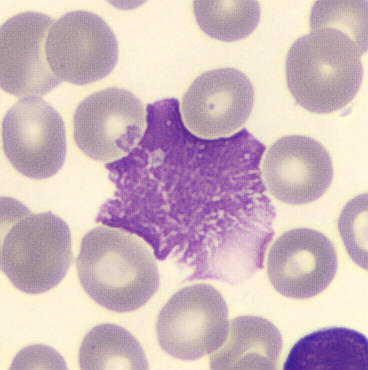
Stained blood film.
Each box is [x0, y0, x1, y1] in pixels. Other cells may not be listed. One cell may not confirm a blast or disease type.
[94, 100, 278, 286]: lysed cell